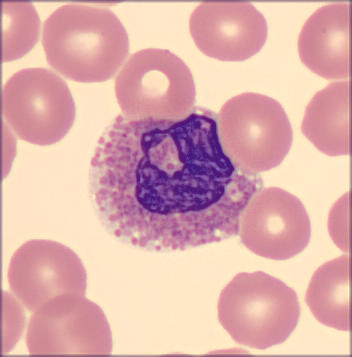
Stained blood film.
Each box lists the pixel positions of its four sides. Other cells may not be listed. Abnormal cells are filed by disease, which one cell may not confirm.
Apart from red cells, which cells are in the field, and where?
Eosinophil: left=88, top=103, right=257, bottom=254